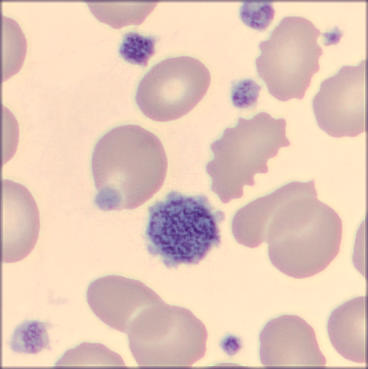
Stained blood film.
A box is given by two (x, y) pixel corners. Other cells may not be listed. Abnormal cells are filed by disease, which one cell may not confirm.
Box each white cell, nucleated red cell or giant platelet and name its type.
Giant platelet: (142, 190)-(222, 269)